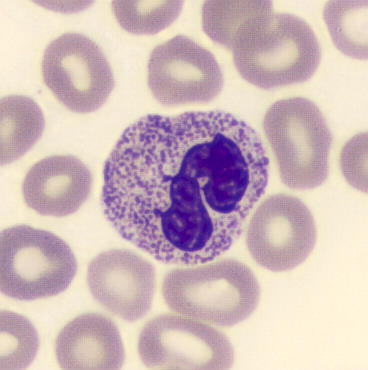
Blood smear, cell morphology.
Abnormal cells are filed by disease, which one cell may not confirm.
Neutrophil.